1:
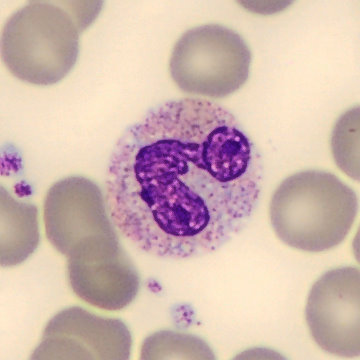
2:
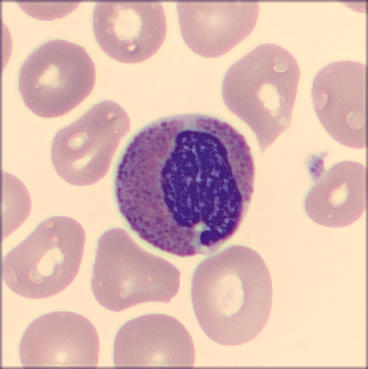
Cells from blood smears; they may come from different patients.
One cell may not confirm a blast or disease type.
1: neutrophil
2: eosinophil